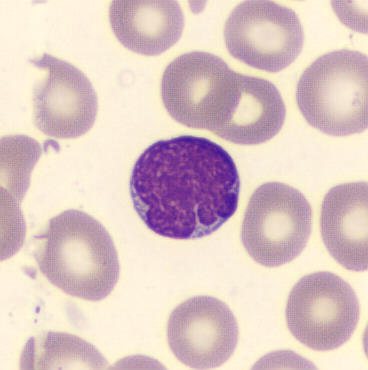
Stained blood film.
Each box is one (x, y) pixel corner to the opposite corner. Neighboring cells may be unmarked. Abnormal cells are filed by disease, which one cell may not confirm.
Mantle cell lymphoma cell: (127, 133) to (242, 242)